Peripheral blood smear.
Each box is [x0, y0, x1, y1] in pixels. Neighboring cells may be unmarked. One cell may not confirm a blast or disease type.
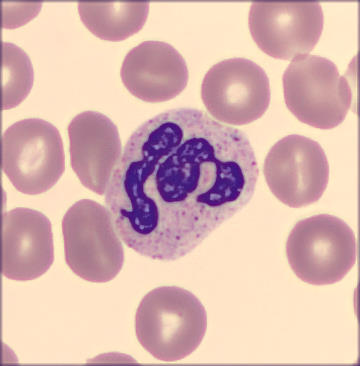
[105, 106, 258, 262]: neutrophil